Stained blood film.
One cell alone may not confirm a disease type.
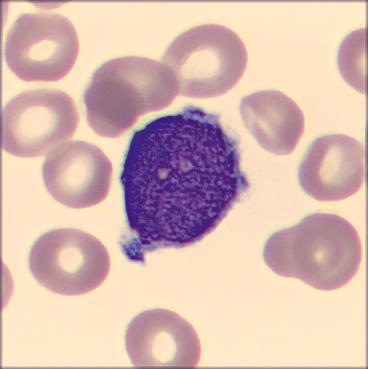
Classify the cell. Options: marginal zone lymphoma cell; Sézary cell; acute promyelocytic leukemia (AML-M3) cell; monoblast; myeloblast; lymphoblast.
Acute promyelocytic leukemia (AML-M3) cell.